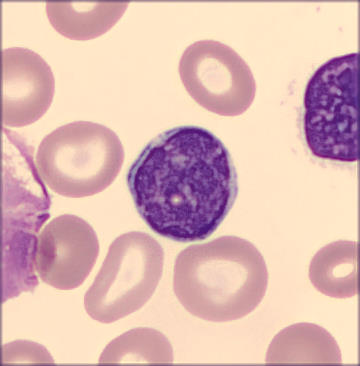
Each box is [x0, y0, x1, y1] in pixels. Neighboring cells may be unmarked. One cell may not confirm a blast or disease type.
Blood smear, cell morphology.
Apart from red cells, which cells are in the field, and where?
Chronic lymphocytic leukemia cell: [125, 123, 239, 243]
Lysed cell: [290, 22, 360, 155]